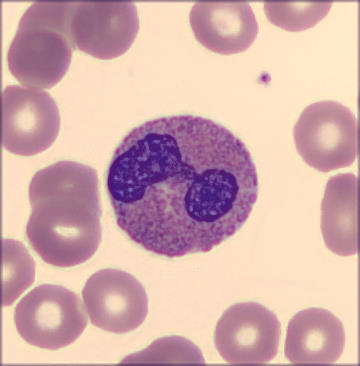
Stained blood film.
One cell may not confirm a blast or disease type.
Eosinophil.